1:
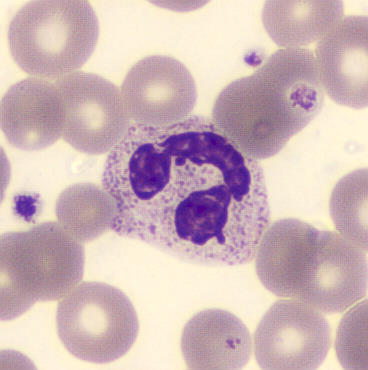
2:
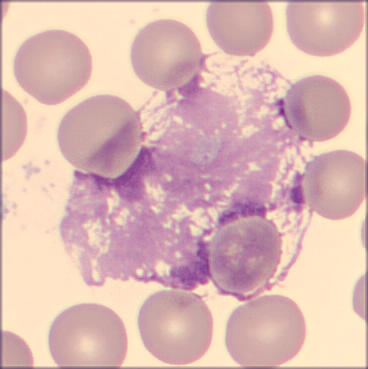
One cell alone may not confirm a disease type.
Cells from blood smears; they may come from different patients.
1: neutrophil
2: lysed cell